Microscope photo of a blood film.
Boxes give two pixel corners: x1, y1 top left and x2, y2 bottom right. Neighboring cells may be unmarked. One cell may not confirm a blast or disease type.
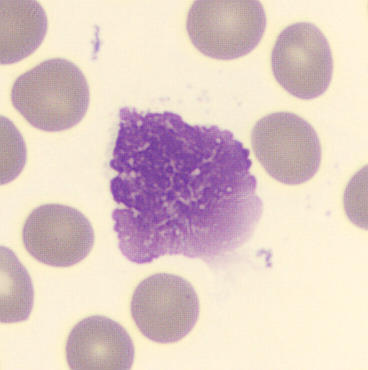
x1=103 y1=105 x2=261 y2=266: lysed cell